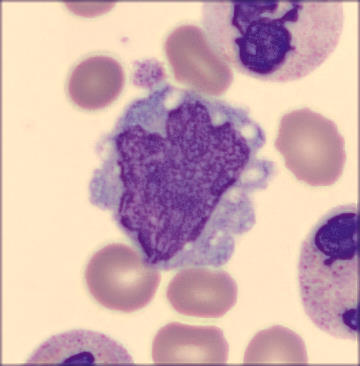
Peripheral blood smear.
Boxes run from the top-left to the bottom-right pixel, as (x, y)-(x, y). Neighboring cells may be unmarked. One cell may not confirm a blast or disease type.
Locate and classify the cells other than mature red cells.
Monocyte: (85, 83)-(274, 269)
Neutrophil: (202, 0)-(342, 97)
Acute promyelocytic leukemia (AML-M3) cell: (302, 175)-(359, 338)
3 cells are marked: monocyte (1), neutrophil (1) and acute promyelocytic leukemia (AML-M3) cell (1).